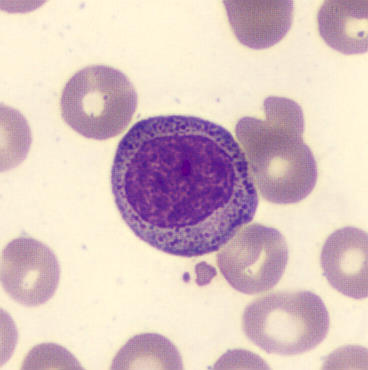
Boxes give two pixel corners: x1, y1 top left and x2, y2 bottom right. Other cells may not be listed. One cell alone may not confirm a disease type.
Stained blood film.
Myelocyte: x1=107 y1=112 x2=257 y2=260